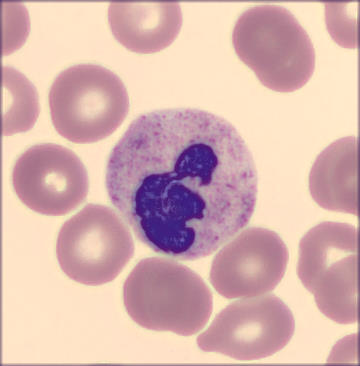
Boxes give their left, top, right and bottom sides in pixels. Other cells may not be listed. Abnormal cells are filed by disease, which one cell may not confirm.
Blood smear, cell morphology.
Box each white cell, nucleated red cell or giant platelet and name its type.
Neutrophil: left=105, top=104, right=258, bottom=258